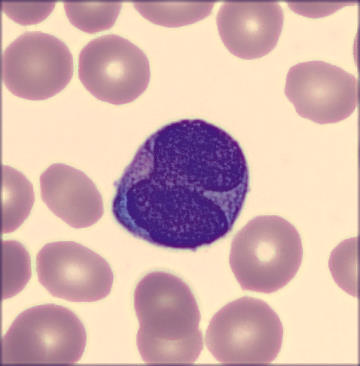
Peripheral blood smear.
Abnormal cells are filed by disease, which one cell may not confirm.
Acute promyelocytic leukemia (AML-M3) cell.